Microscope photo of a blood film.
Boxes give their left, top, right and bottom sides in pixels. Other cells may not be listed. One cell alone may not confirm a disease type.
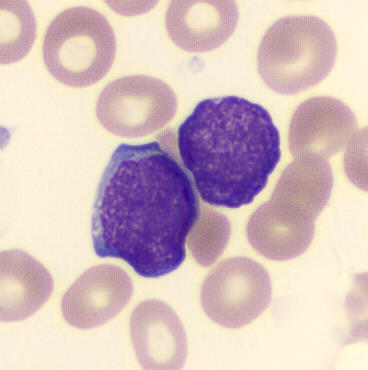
Mantle cell lymphoma cell: left=89, top=137, right=200, bottom=277
Mantle cell lymphoma cell: left=178, top=91, right=280, bottom=209